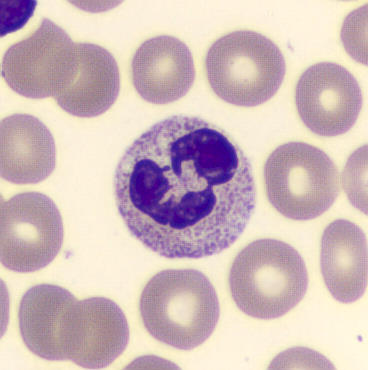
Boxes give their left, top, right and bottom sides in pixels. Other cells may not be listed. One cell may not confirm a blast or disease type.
Microscope photo of a blood film.
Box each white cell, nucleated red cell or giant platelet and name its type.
Neutrophil: left=104, top=92, right=276, bottom=268